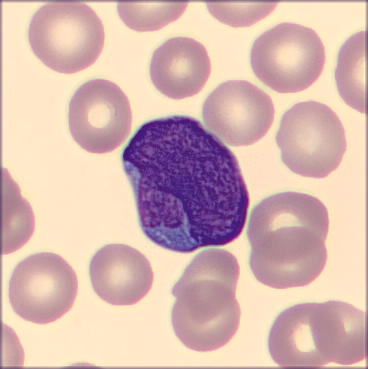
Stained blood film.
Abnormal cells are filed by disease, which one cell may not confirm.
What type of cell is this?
The cell is a lymphoblast.